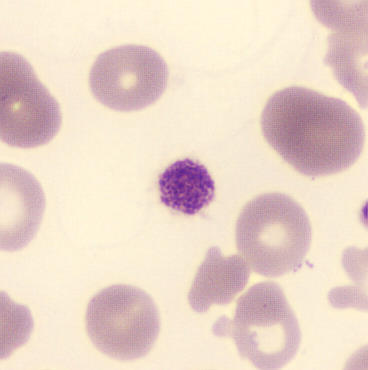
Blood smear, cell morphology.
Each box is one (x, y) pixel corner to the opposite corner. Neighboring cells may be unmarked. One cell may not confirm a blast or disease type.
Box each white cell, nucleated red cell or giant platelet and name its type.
Giant platelet: (154, 156) to (217, 217)